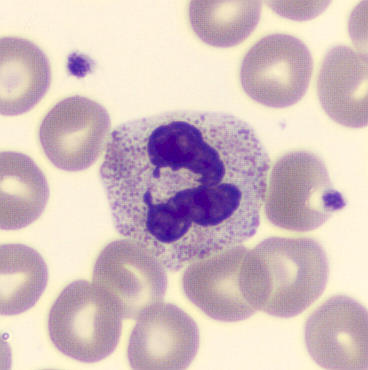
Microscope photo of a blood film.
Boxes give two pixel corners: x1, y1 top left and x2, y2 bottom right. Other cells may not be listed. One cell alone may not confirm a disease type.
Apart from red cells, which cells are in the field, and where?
Neutrophil: x1=95 y1=105 x2=268 y2=272